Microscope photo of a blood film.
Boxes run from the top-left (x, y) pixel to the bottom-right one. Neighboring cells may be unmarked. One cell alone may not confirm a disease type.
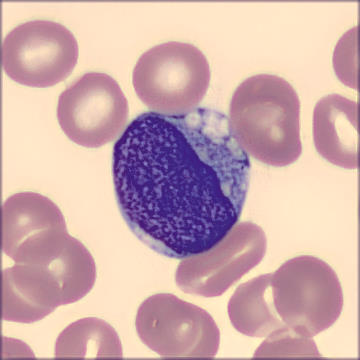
Myeloblast: (109, 103) to (253, 261)